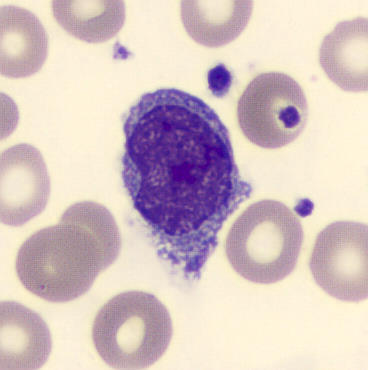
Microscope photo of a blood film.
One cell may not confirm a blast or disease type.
The cell is a monocyte.